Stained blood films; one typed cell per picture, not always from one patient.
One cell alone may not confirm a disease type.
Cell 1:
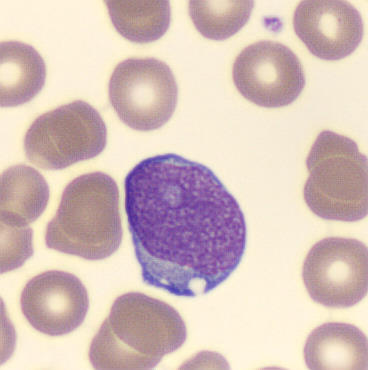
Undifferentiated blast.
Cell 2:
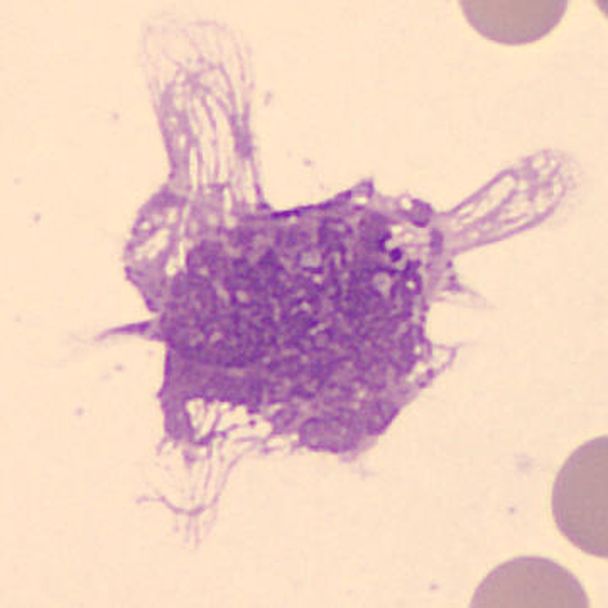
Lysed cell.
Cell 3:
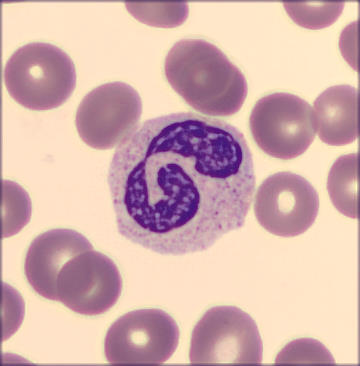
Neutrophil.
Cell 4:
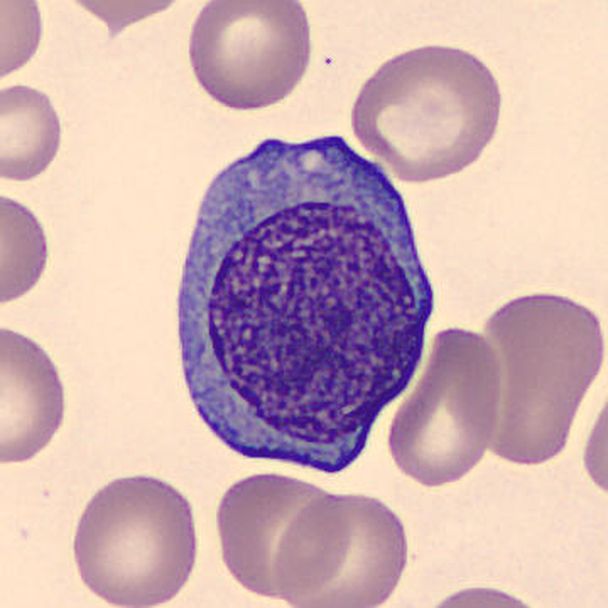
Monoblast.